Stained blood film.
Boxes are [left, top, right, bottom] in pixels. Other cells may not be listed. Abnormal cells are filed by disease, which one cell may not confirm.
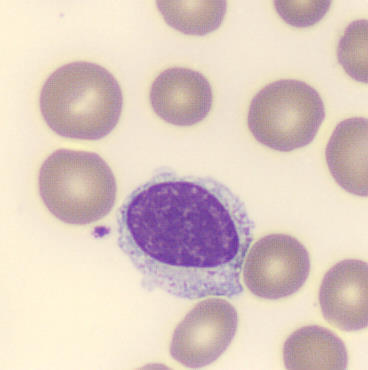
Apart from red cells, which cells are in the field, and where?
Large granular lymphocyte: [116, 165, 256, 302]